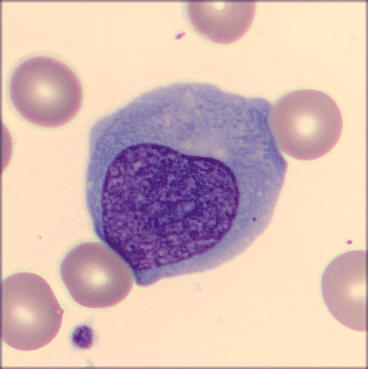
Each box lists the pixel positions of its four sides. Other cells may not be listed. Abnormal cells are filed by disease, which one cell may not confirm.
Blood smear, cell morphology.
Hyperbasophilic/activated lymphocyte: left=83, top=78, right=285, bottom=282